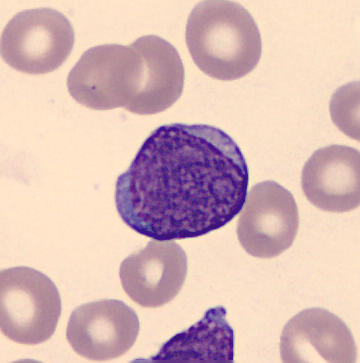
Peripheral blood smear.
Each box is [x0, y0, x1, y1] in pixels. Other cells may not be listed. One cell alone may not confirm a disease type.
[113, 120, 251, 242]: lymphoblast